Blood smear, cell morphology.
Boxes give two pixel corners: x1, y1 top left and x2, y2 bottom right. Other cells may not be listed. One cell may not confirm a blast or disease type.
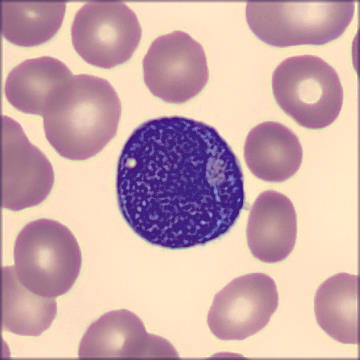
x1=112 y1=114 x2=246 y2=252: acute promyelocytic leukemia (AML-M3) cell